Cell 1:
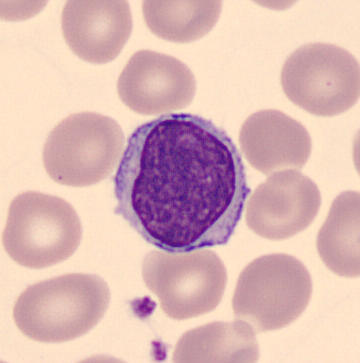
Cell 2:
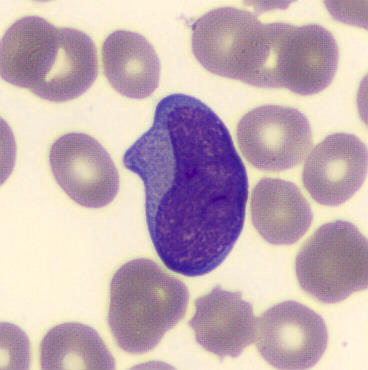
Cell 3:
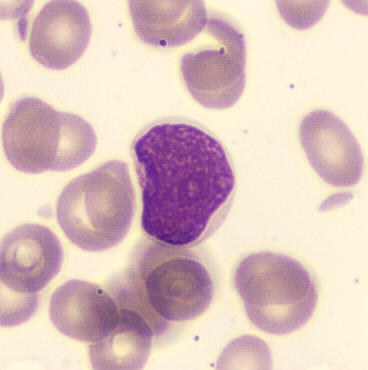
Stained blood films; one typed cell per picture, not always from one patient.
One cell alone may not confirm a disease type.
Cell 1: marginal zone lymphoma cell
Cell 2: undifferentiated blast
Cell 3: lymphoblast